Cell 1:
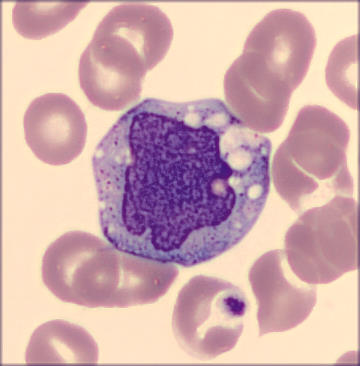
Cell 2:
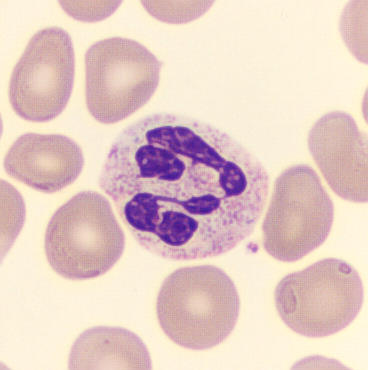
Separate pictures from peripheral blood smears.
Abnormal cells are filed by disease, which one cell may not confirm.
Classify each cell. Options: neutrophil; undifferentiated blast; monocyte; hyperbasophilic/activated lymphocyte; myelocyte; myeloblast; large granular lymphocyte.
Cell 1: monocyte
Cell 2: neutrophil